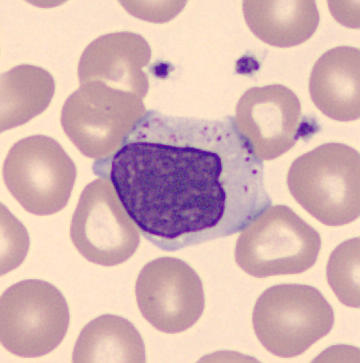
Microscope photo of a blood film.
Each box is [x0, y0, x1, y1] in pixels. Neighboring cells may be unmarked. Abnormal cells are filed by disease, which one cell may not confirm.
[108, 108, 263, 253]: large granular lymphocyte